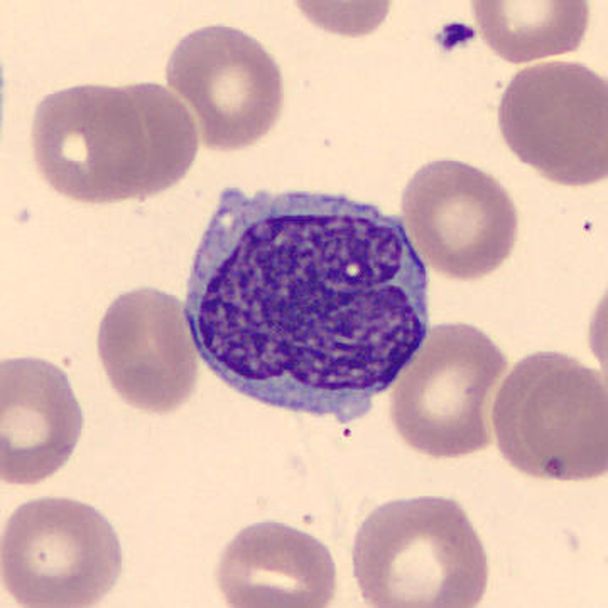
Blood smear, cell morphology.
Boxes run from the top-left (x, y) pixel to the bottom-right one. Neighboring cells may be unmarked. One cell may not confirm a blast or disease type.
Monoblast: (183, 183) to (432, 420)